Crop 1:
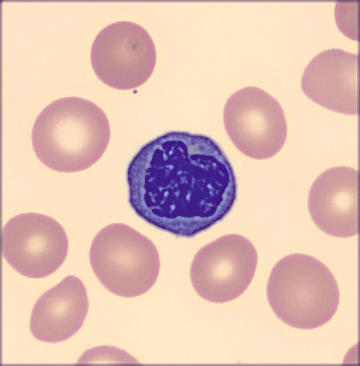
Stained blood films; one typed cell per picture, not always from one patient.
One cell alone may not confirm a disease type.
Erythroblast.
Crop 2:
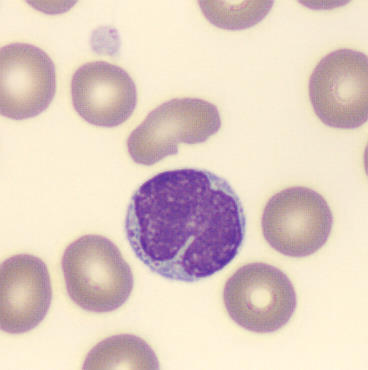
Large granular lymphocyte.